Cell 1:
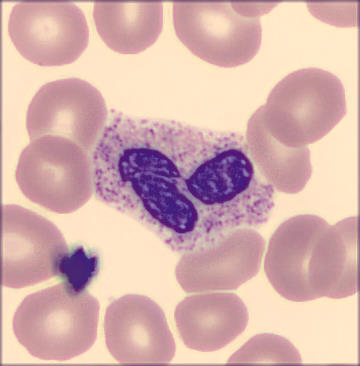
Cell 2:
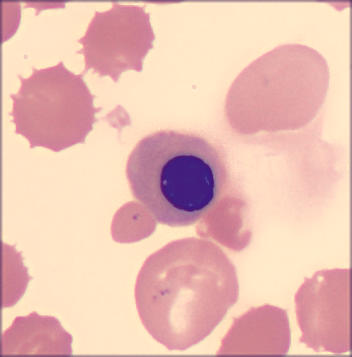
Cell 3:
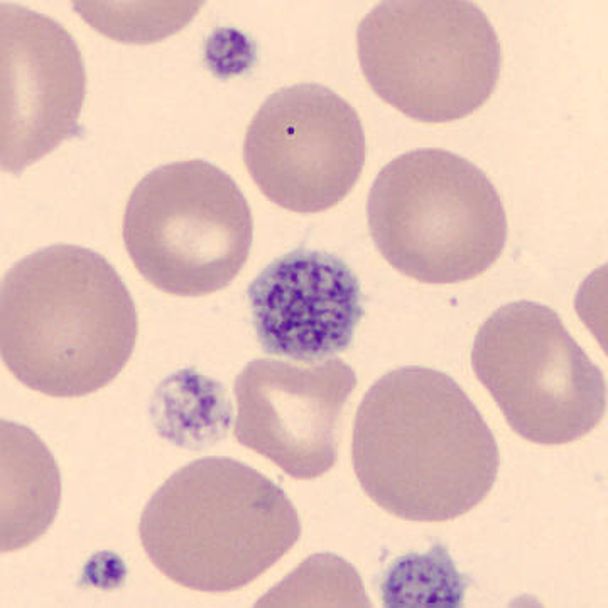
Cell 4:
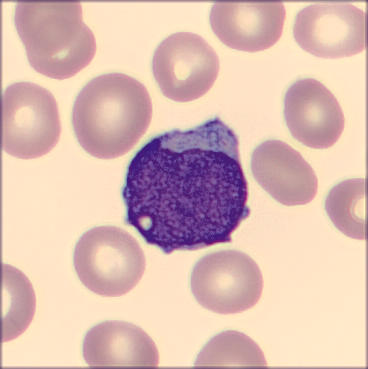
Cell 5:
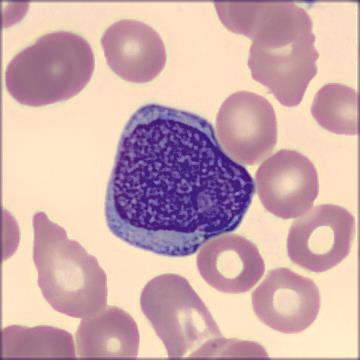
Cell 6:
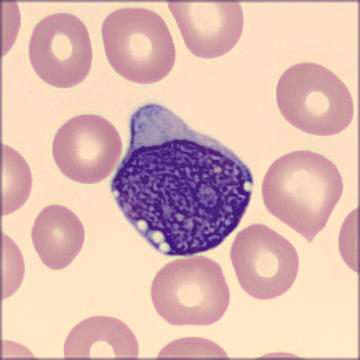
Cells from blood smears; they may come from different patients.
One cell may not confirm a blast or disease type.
Cell 1: neutrophil
Cell 2: erythroblast
Cell 3: giant platelet
Cell 4: acute promyelocytic leukemia (AML-M3) cell
Cell 5: lymphoblast
Cell 6: undifferentiated blast